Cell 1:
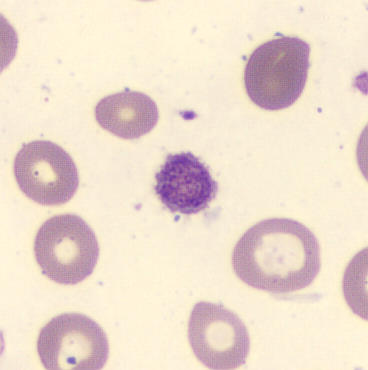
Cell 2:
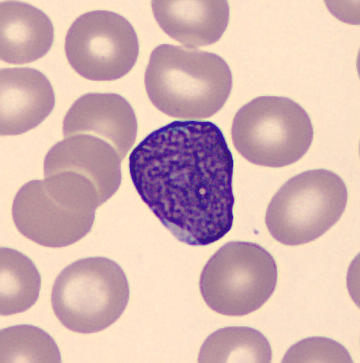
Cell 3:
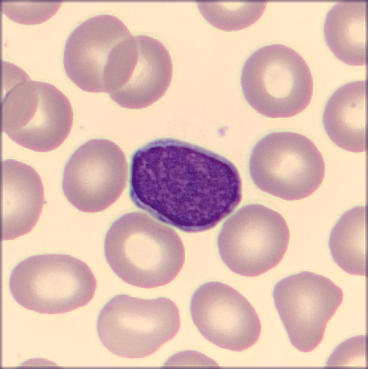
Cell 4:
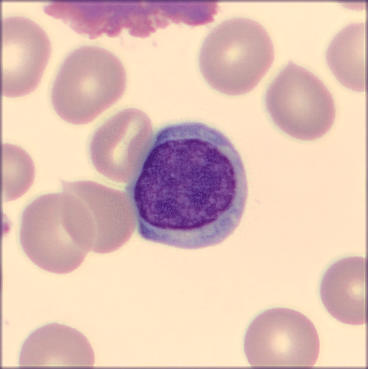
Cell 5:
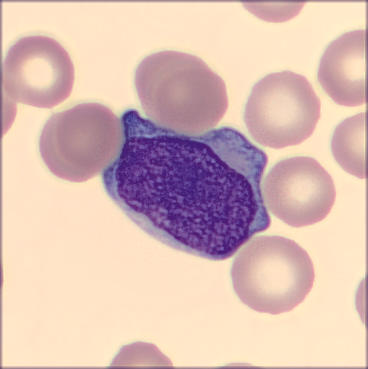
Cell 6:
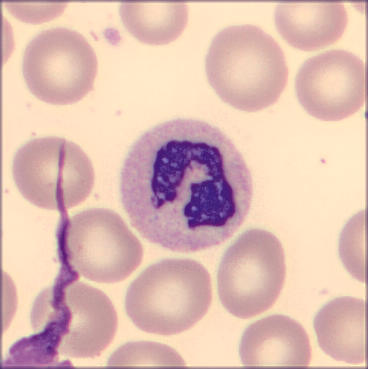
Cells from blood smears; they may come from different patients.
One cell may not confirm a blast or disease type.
Cell 1: giant platelet
Cell 2: lymphoblast
Cell 3: lymphocyte
Cell 4: chronic lymphocytic leukemia cell
Cell 5: undifferentiated blast
Cell 6: neutrophil